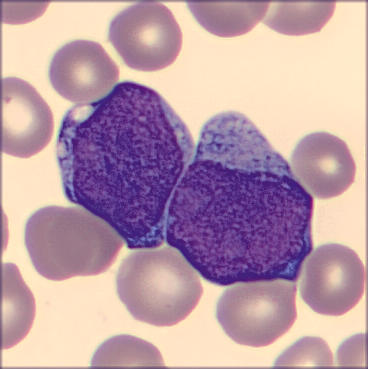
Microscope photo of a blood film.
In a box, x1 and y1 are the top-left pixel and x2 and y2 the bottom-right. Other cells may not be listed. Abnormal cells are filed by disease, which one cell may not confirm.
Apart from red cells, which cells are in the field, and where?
Myeloblast: x1=54 y1=81 x2=192 y2=250
Myeloblast: x1=165 y1=110 x2=313 y2=287